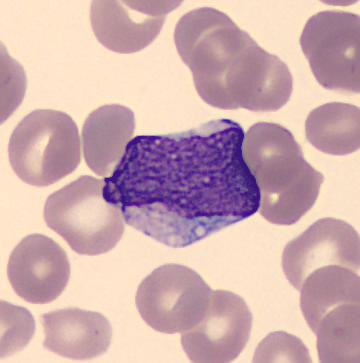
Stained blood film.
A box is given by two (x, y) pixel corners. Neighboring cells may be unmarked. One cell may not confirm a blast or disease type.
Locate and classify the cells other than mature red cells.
Myeloblast: (101, 117)-(261, 251)